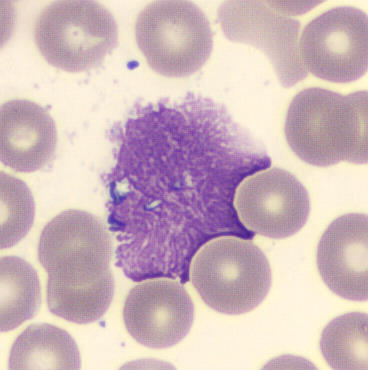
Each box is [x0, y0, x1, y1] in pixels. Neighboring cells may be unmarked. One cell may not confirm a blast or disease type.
Stained blood film.
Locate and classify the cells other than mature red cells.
Lysed cell: [98, 91, 267, 289]